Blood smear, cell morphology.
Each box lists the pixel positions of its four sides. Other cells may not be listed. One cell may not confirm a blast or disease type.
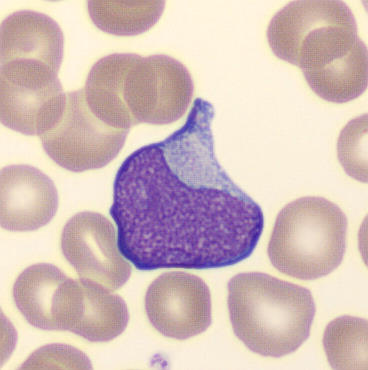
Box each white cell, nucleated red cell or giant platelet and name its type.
Myeloblast: left=108, top=102, right=266, bottom=272